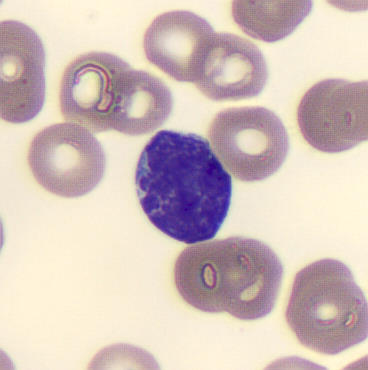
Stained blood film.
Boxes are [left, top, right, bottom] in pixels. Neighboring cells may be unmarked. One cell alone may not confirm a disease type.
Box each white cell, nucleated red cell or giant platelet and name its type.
Lymphoblast: [131, 125, 233, 245]